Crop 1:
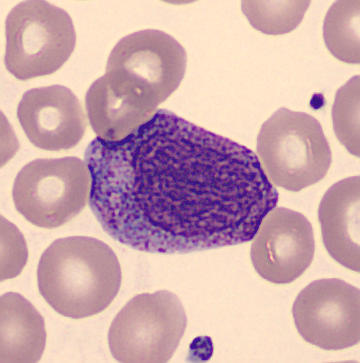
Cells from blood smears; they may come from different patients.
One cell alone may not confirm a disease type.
Promyelocyte.
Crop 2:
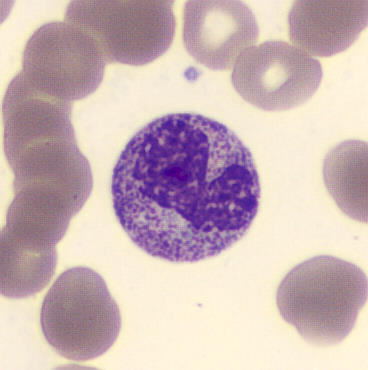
Metamyelocyte.
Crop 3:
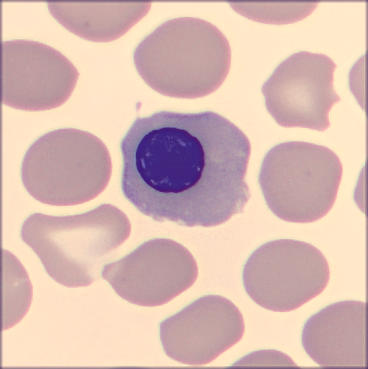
Erythroblast.